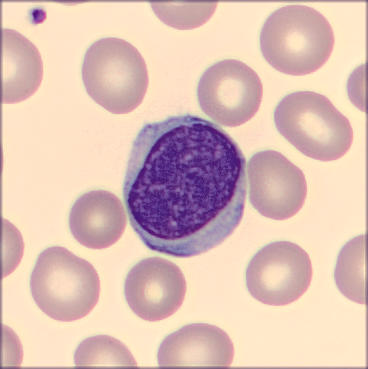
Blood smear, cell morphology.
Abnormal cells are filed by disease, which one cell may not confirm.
Classified as a chronic lymphocytic leukemia cell.